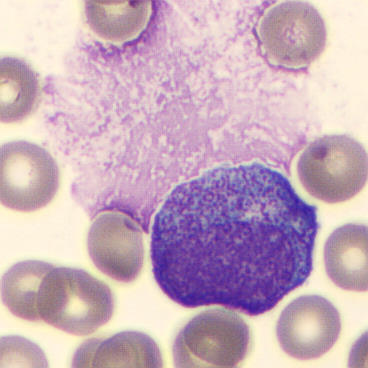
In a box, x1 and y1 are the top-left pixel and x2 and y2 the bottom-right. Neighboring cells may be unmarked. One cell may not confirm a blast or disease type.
Blood smear, cell morphology.
Lysed cell: x1=62 y1=7 x2=319 y2=164
Promyelocyte: x1=148 y1=154 x2=321 y2=314